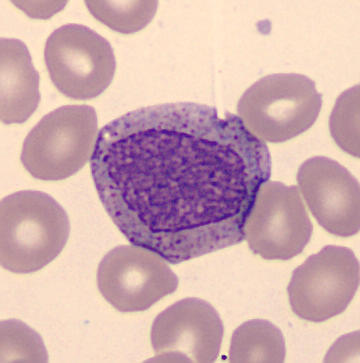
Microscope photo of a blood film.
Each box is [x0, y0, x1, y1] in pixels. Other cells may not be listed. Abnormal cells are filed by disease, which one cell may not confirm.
Myelocyte: [88, 97, 268, 264]